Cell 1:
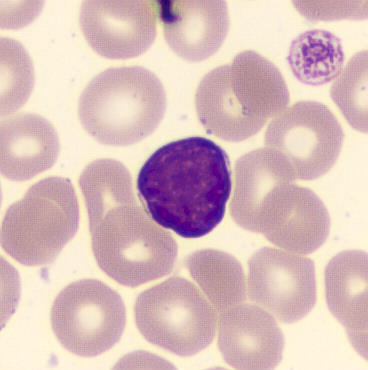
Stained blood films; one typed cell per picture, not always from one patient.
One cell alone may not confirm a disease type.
Follicular lymphoma cell.
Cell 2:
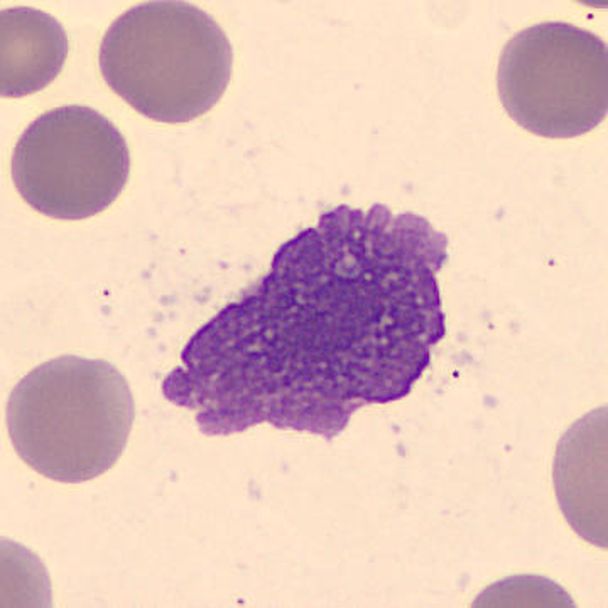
Lysed cell.